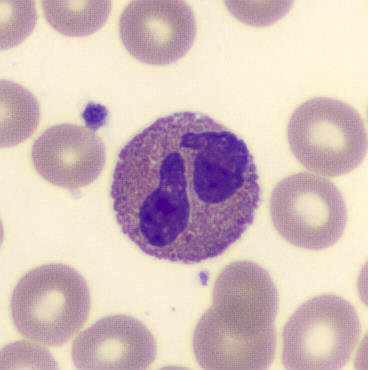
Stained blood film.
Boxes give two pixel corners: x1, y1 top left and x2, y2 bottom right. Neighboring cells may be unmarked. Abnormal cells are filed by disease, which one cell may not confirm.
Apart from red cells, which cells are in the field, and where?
Eosinophil: x1=108 y1=108 x2=264 y2=266